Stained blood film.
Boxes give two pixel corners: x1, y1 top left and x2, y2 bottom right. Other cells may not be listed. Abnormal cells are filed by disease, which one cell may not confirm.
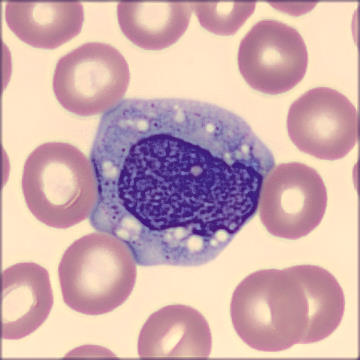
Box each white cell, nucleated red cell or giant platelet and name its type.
Monocyte: x1=84 y1=92 x2=275 y2=270